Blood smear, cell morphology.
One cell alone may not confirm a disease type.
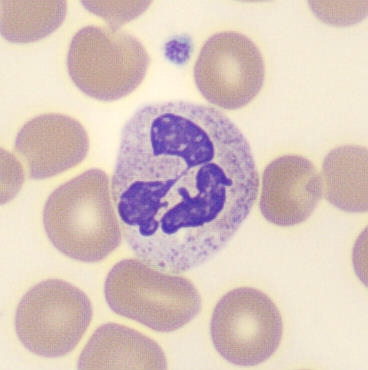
Classified as a neutrophil.